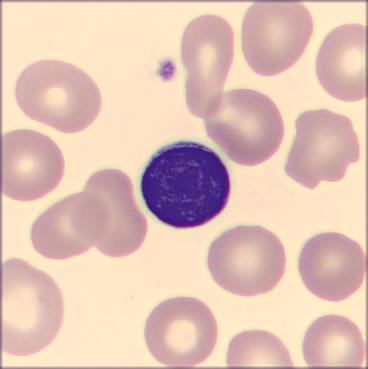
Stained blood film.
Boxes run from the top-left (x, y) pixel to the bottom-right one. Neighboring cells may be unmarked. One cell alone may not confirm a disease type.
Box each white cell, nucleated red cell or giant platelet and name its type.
Chronic lymphocytic leukemia cell: (138, 137) to (231, 228)